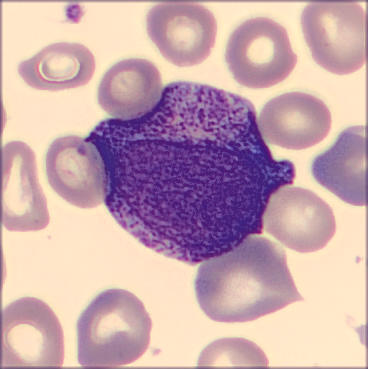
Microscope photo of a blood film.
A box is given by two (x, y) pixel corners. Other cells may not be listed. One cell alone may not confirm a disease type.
Promyelocyte: (84, 79)-(290, 267)